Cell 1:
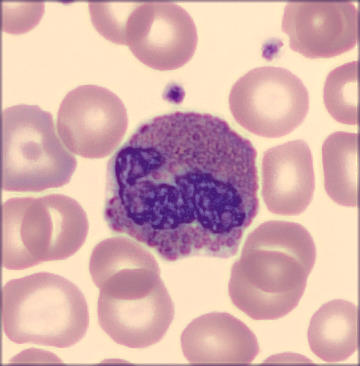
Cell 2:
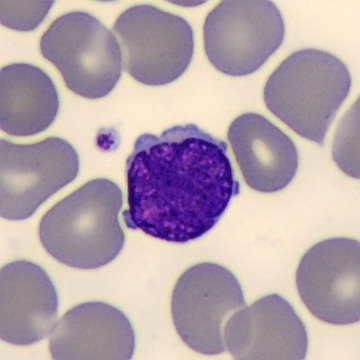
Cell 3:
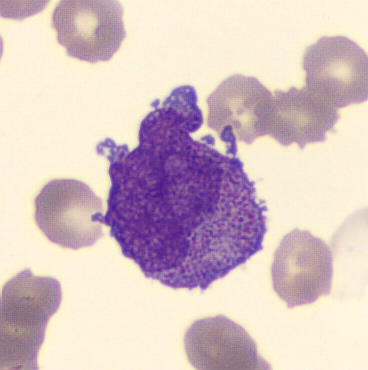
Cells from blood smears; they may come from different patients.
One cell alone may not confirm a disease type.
Cell 1: eosinophil
Cell 2: follicular lymphoma cell
Cell 3: acute promyelocytic leukemia (AML-M3) cell